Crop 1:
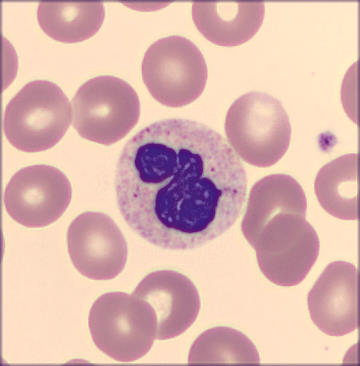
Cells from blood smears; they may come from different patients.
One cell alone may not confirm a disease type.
Neutrophil.
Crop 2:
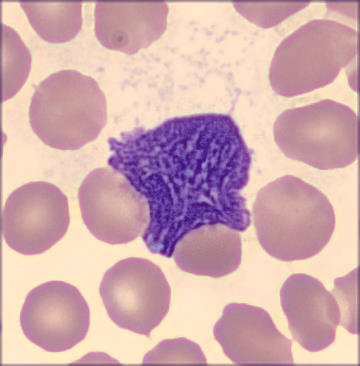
Lysed cell.
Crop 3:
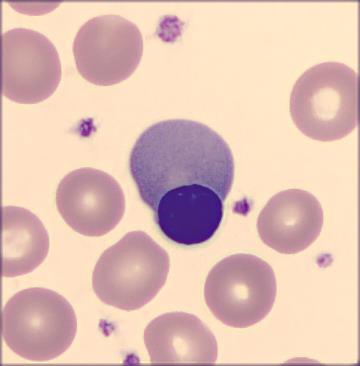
Erythroblast.